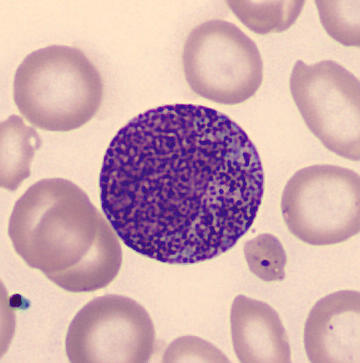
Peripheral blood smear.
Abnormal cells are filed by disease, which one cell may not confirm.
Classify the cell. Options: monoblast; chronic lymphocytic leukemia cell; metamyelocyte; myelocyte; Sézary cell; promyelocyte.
The cell is a promyelocyte.